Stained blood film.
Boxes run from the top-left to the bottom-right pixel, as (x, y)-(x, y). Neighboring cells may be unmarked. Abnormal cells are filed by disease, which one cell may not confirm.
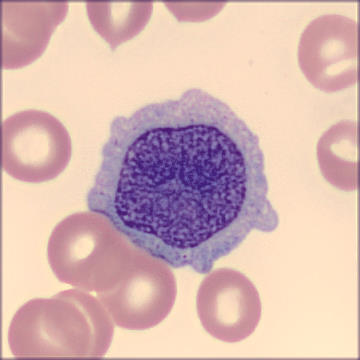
Monoblast: (85, 88)-(278, 275)